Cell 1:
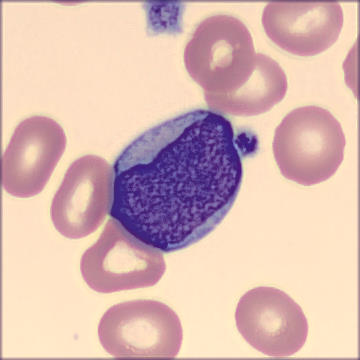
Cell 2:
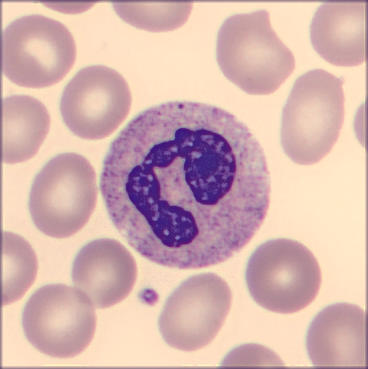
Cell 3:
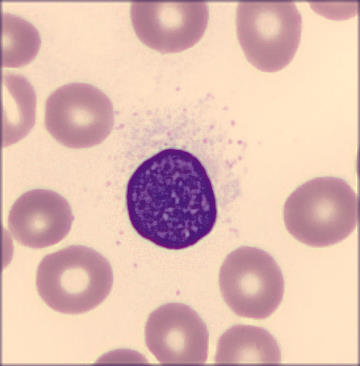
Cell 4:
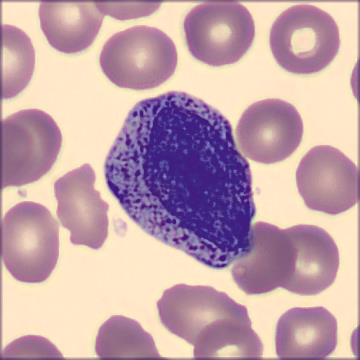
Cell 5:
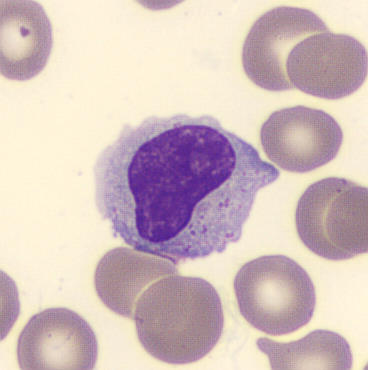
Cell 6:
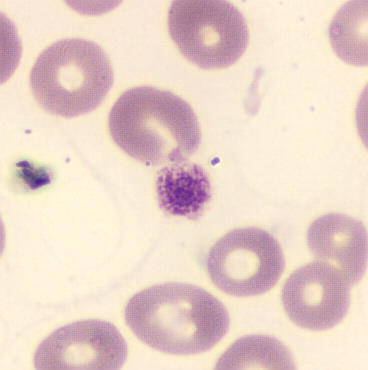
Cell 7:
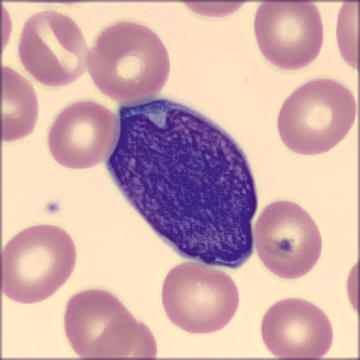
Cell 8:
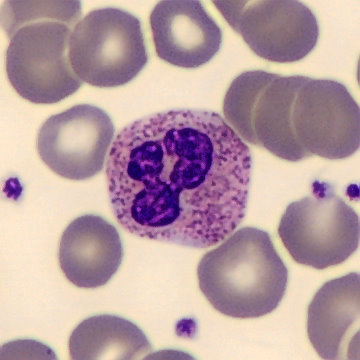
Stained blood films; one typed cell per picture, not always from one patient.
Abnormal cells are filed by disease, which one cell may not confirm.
Cell 1: myeloblast
Cell 2: neutrophil
Cell 3: lysed cell
Cell 4: acute promyelocytic leukemia (AML-M3) cell
Cell 5: large granular lymphocyte
Cell 6: giant platelet
Cell 7: undifferentiated blast
Cell 8: neutrophil